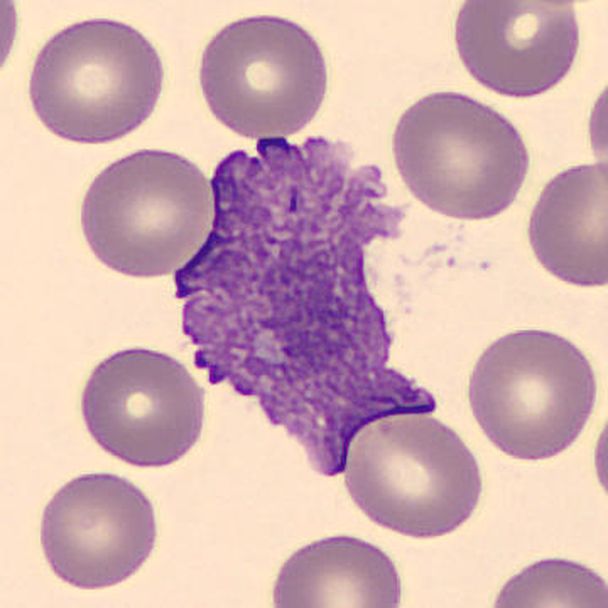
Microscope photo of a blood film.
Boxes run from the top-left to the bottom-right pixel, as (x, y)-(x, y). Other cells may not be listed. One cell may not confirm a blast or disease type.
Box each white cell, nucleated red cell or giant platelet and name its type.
Lysed cell: (171, 133)-(418, 478)